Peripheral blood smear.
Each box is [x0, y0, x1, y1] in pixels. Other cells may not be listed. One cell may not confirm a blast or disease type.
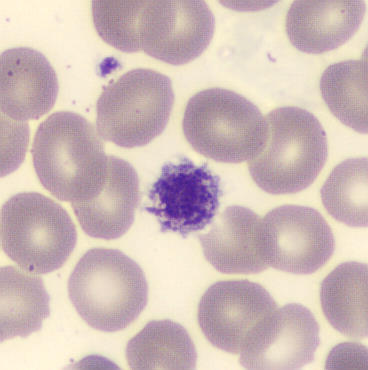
Giant platelet: [145, 155, 222, 238]